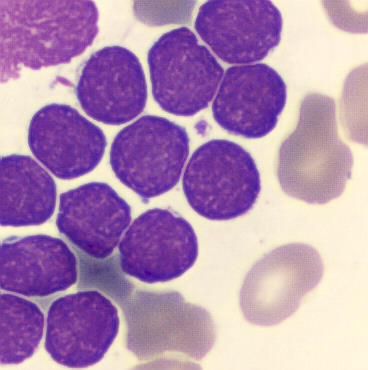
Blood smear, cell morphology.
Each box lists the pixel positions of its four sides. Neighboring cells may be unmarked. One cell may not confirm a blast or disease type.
6 cells are marked: follicular lymphoma cell (6).
left=44, top=290, right=121, bottom=369: follicular lymphoma cell
left=51, top=171, right=121, bottom=248: follicular lymphoma cell
left=56, top=35, right=160, bottom=112: follicular lymphoma cell
left=114, top=200, right=187, bottom=292: follicular lymphoma cell
left=177, top=123, right=262, bottom=220: follicular lymphoma cell
left=215, top=52, right=307, bottom=134: follicular lymphoma cell